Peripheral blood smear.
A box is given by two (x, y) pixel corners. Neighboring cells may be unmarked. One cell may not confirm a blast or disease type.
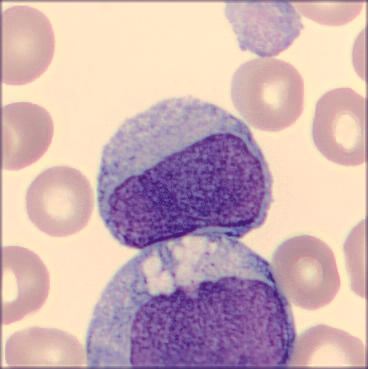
Monoblast: (66, 230)-(327, 369)
Monoblast: (94, 95)-(269, 257)